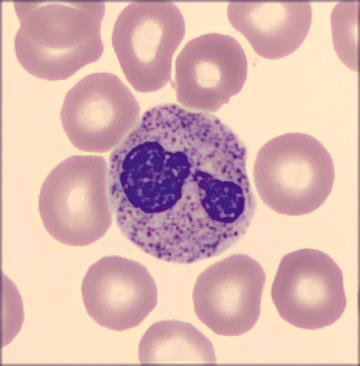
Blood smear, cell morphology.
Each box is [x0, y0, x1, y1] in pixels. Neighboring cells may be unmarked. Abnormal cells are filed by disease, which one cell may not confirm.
Neutrophil: [107, 104, 255, 266]